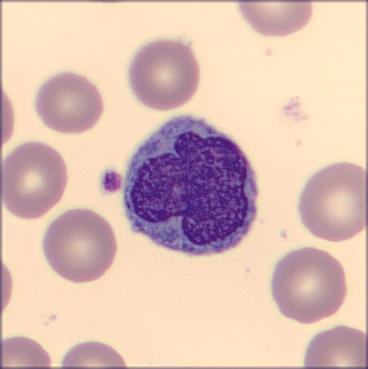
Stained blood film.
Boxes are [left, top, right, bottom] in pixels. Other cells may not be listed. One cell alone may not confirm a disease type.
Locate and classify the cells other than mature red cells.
Monocyte: [121, 113, 260, 260]